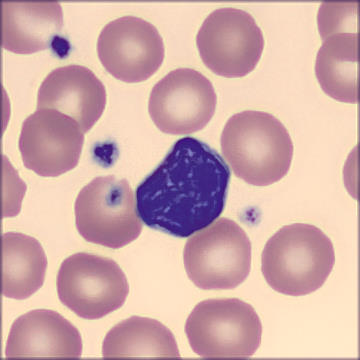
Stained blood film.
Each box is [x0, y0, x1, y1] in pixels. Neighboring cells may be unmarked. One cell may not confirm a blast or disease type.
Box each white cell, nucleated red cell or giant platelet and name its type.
Chronic lymphocytic leukemia cell: [134, 134, 230, 237]